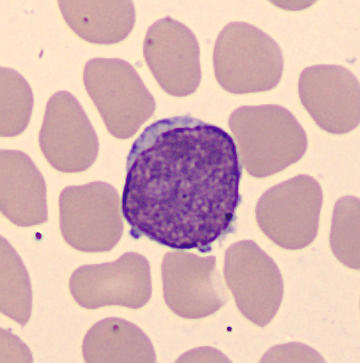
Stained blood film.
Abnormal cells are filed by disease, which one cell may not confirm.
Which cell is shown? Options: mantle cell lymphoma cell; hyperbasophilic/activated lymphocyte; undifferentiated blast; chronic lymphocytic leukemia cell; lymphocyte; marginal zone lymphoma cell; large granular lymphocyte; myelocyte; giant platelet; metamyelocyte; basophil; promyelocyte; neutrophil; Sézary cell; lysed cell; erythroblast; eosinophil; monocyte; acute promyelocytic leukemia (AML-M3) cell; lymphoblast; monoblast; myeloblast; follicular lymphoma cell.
Mantle cell lymphoma cell.